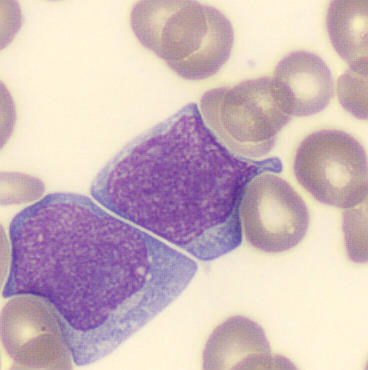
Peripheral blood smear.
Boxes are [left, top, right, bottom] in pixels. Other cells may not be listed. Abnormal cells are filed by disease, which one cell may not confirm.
Undifferentiated blast: [5, 193, 188, 365]
Undifferentiated blast: [87, 99, 253, 328]